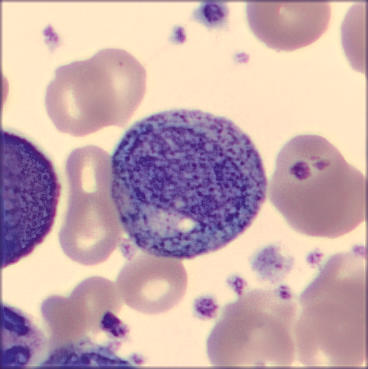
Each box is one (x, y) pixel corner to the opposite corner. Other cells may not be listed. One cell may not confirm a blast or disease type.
Blood smear, cell morphology.
Promyelocyte: (107, 107) to (267, 261)